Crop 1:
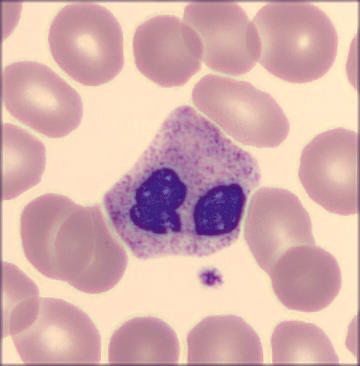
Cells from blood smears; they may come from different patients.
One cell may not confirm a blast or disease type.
Neutrophil.
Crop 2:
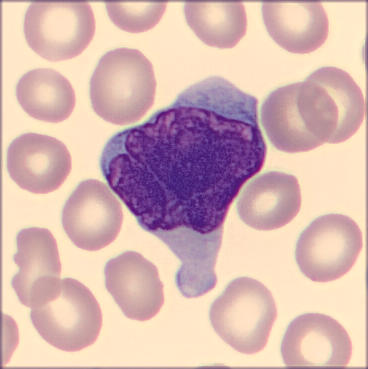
Sézary cell.
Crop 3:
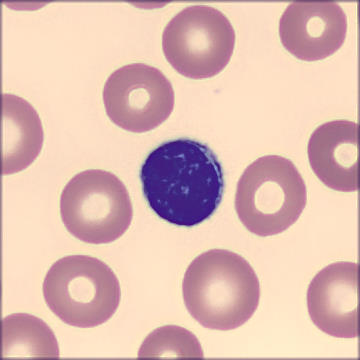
Chronic lymphocytic leukemia cell.
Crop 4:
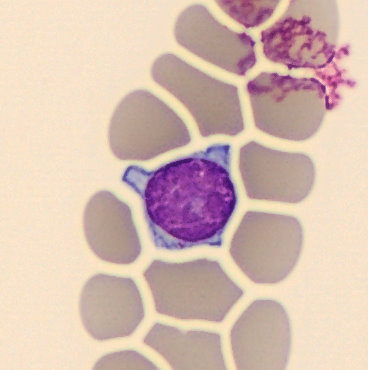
Lymphocyte.
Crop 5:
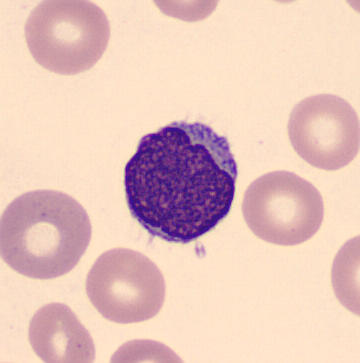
Marginal zone lymphoma cell.
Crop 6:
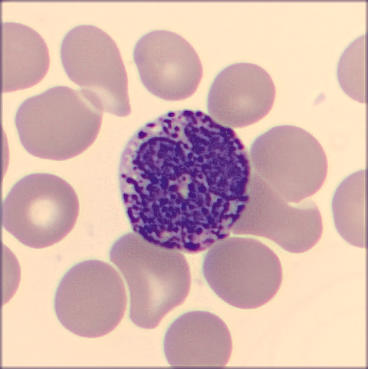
Basophil.
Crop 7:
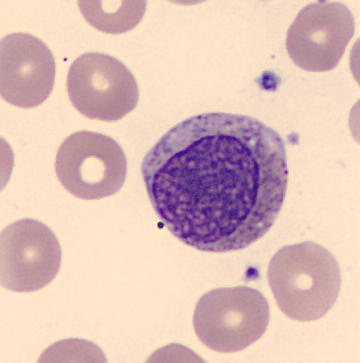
Myelocyte.
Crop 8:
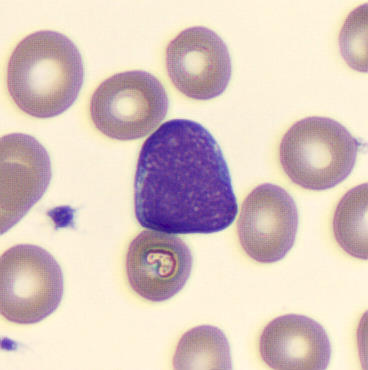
Lymphoblast.